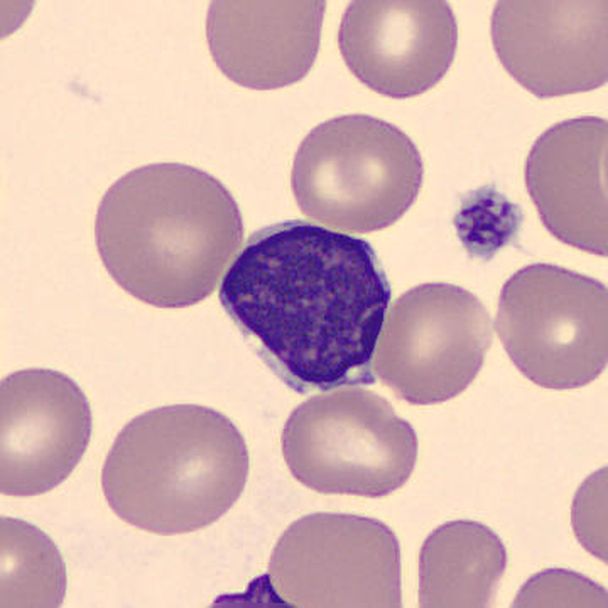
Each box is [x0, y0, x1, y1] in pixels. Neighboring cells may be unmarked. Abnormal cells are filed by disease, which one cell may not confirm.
Stained blood film.
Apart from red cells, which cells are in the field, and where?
Chronic lymphocytic leukemia cell: [220, 220, 394, 395]